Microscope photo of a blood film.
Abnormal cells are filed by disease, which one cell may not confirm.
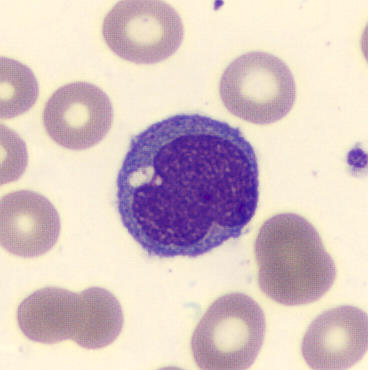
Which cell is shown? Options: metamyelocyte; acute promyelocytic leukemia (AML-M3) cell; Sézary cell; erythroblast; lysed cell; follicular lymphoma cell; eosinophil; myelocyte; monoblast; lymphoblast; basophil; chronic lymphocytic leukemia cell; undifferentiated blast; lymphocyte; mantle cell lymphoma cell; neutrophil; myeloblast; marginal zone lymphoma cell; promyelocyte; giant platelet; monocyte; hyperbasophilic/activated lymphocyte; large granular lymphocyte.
Monocyte.